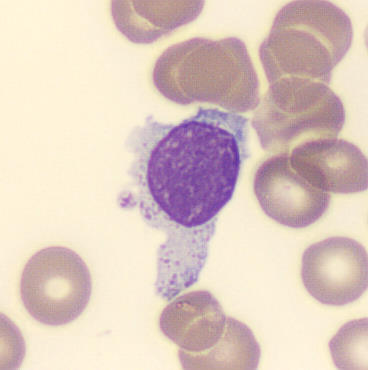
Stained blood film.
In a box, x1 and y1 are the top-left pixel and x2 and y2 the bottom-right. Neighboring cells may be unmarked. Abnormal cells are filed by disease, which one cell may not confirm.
x1=127 y1=99 x2=250 y2=288: large granular lymphocyte